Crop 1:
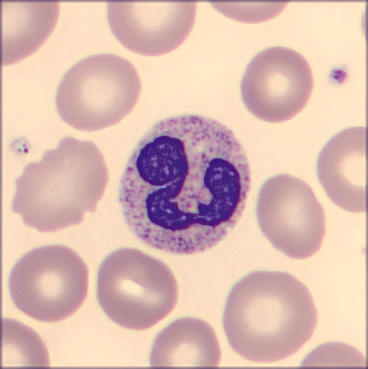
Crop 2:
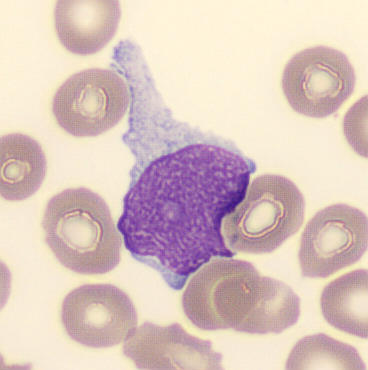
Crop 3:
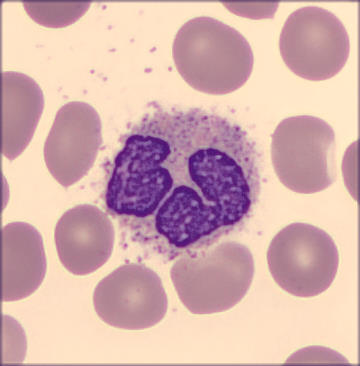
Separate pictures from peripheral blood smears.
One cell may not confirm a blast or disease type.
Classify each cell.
Crop 1: neutrophil
Crop 2: myeloblast
Crop 3: lysed cell